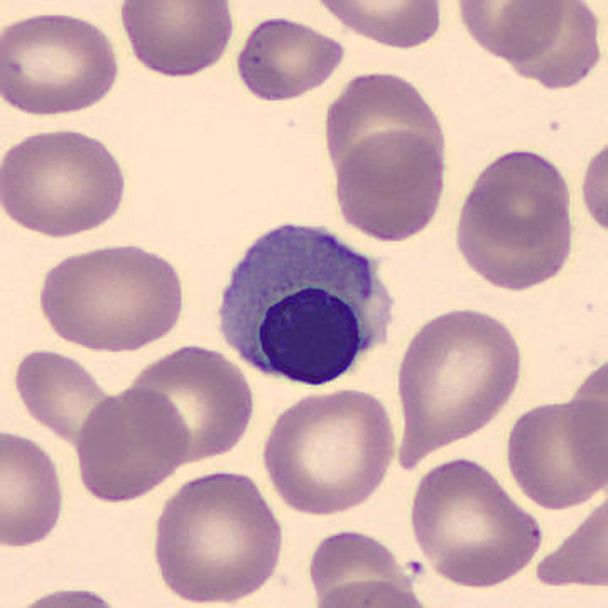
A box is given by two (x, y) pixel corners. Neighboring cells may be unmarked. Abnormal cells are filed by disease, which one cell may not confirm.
Peripheral blood smear.
Erythroblast: (218, 221)-(393, 385)